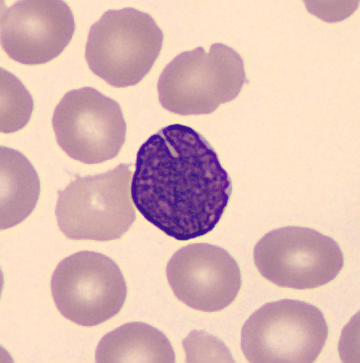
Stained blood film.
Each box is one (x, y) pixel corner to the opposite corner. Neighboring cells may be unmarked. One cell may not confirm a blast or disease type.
Follicular lymphoma cell: (130, 121) to (231, 242)